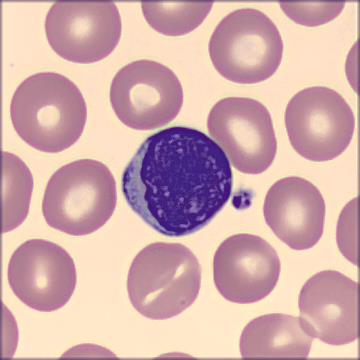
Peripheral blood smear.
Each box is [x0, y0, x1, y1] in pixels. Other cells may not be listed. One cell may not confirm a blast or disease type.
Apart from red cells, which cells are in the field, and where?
Chronic lymphocytic leukemia cell: [121, 124, 233, 238]